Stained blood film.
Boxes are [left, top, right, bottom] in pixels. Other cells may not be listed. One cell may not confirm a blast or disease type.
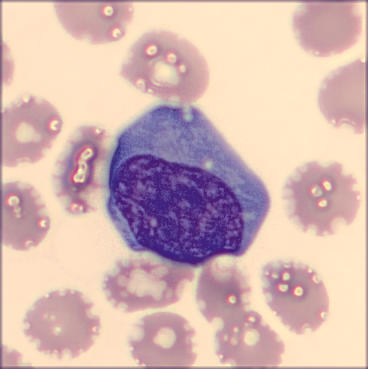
Hyperbasophilic/activated lymphocyte: [102, 102, 271, 270]